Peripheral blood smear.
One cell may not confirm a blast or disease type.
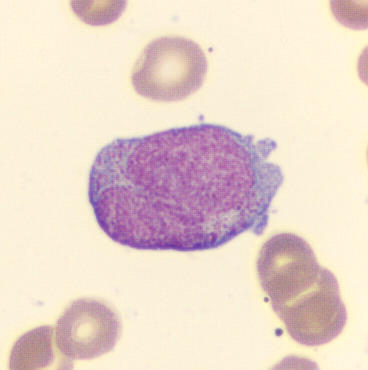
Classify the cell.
Acute promyelocytic leukemia (AML-M3) cell.